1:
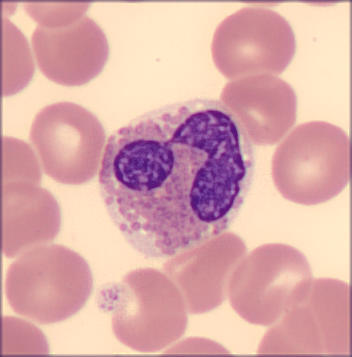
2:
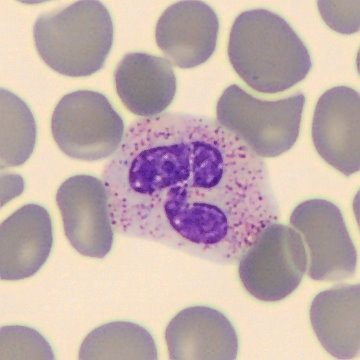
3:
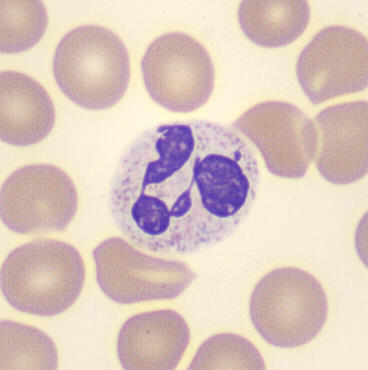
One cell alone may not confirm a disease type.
Cells from blood smears; they may come from different patients.
1: eosinophil
2: neutrophil
3: neutrophil